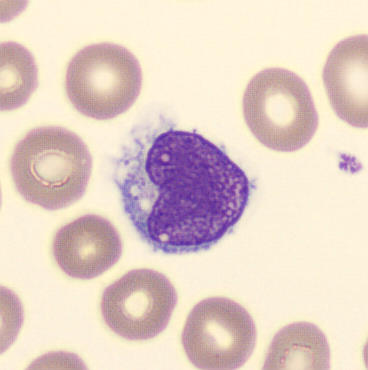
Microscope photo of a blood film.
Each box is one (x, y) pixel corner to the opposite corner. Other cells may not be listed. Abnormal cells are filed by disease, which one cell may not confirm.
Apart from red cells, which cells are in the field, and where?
Monoblast: (109, 106) to (253, 260)